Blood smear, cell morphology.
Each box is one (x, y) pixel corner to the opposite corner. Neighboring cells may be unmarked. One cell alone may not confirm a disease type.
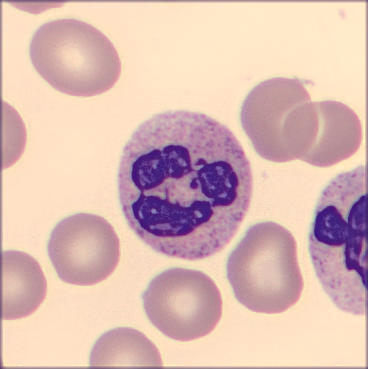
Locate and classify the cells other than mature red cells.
Neutrophil: (95, 80) to (245, 261)
Neutrophil: (294, 162) to (368, 302)